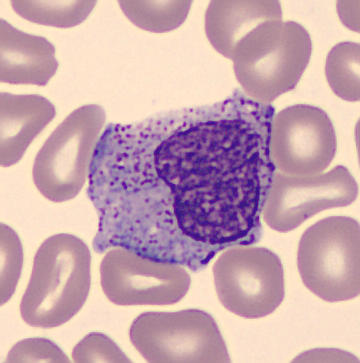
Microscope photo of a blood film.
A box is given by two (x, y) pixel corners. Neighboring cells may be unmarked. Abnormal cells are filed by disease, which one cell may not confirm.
Myelocyte: (83, 90)-(277, 275)